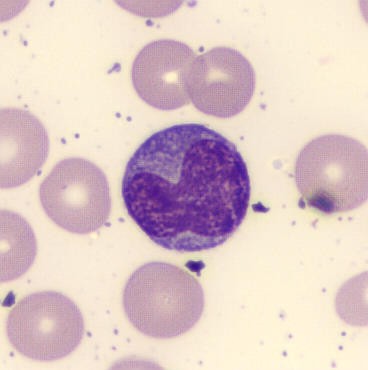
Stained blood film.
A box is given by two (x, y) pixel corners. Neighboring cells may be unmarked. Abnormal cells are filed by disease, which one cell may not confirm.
(120, 119)-(254, 256): lymphoblast